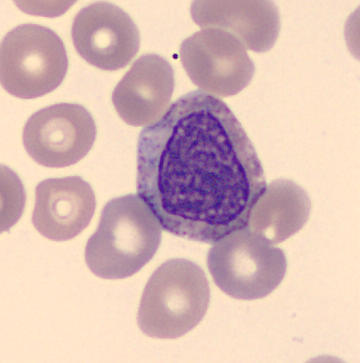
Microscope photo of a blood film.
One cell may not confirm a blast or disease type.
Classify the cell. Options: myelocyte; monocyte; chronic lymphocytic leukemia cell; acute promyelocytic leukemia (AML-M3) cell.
This is a myelocyte.